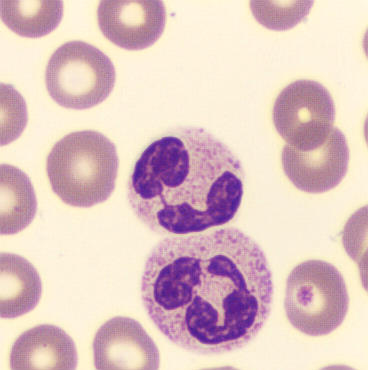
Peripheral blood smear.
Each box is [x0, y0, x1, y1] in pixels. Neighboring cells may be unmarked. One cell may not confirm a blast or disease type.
[126, 122, 245, 235]: neutrophil
[139, 226, 276, 356]: neutrophil